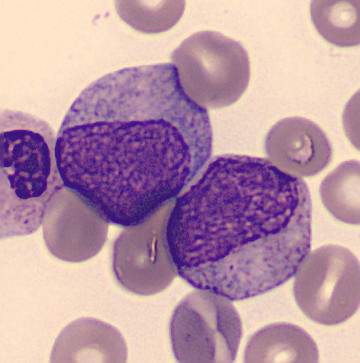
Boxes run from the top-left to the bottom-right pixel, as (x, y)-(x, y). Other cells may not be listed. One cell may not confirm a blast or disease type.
Stained blood film.
(53, 62)-(214, 228): myelocyte
(161, 152)-(312, 302): myelocyte